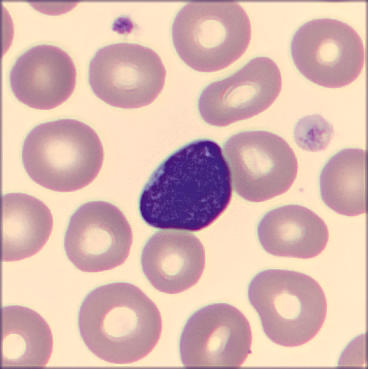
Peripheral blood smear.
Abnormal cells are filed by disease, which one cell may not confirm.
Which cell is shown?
This is a follicular lymphoma cell.